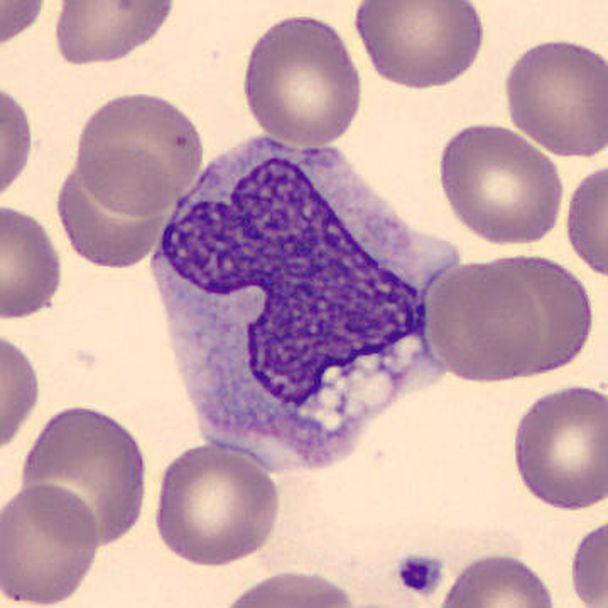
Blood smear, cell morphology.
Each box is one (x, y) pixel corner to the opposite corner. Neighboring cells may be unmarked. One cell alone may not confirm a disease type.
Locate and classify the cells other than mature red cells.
Monocyte: (151, 125) to (437, 478)